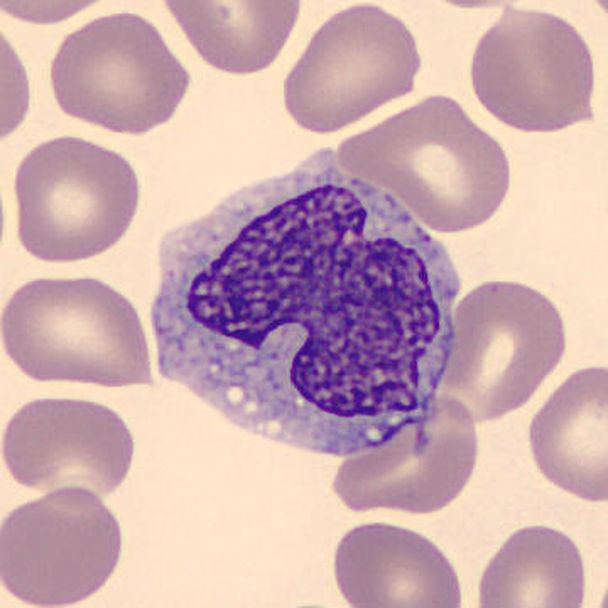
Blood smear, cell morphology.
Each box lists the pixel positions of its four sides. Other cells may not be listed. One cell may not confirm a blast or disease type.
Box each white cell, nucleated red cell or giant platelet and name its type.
Monocyte: left=149, top=145, right=455, bottom=461